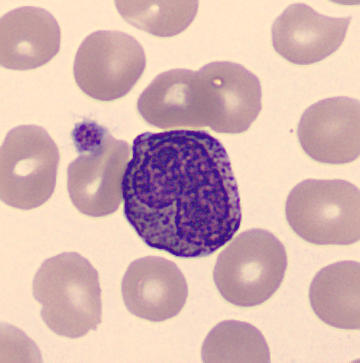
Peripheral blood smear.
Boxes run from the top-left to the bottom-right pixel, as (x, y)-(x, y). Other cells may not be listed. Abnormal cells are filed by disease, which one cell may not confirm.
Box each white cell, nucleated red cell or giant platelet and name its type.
Metamyelocyte: (120, 127)-(241, 258)